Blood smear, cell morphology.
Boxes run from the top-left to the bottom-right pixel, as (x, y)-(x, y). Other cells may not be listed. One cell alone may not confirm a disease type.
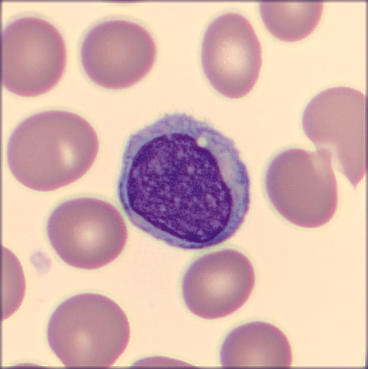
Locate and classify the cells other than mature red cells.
Lymphocyte: (114, 110)-(251, 251)